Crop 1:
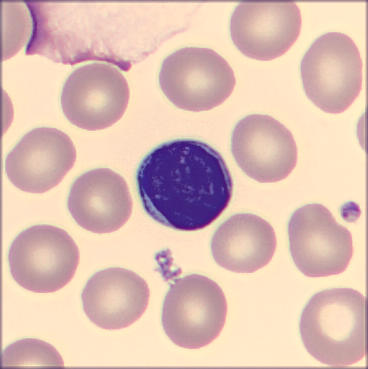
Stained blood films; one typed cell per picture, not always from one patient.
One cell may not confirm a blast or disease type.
Chronic lymphocytic leukemia cell.
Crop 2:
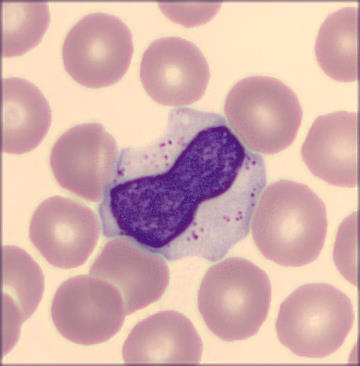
Large granular lymphocyte.